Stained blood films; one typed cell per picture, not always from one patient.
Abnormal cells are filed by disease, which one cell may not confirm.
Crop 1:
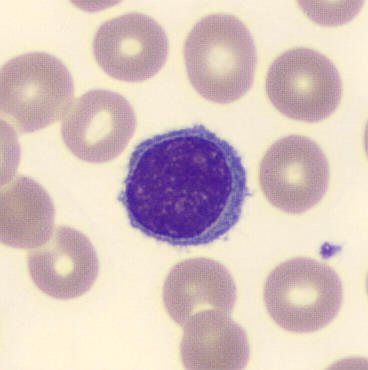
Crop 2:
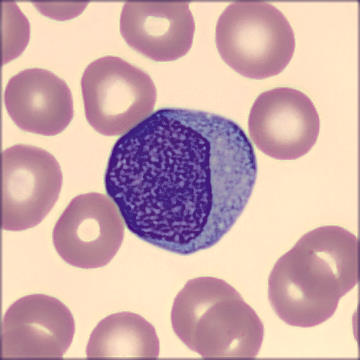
Crop 1: marginal zone lymphoma cell
Crop 2: myeloblast